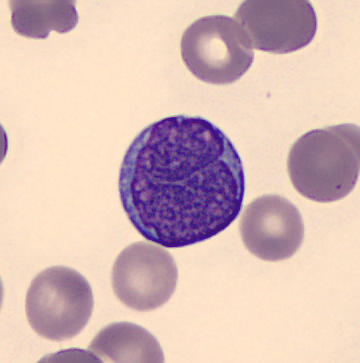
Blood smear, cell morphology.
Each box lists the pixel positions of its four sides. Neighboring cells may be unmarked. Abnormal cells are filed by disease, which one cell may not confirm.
Lymphoblast: left=116, top=113, right=248, bottom=250